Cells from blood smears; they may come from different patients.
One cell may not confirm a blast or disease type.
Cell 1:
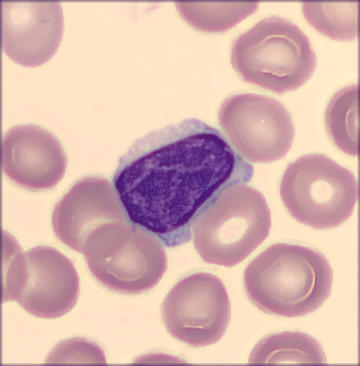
Chronic lymphocytic leukemia cell.
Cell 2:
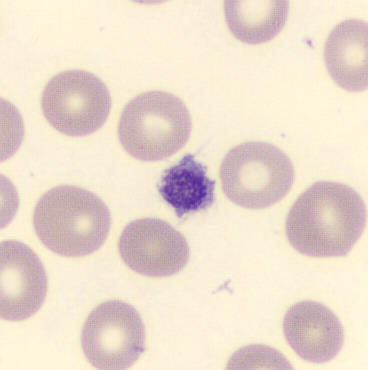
Giant platelet.